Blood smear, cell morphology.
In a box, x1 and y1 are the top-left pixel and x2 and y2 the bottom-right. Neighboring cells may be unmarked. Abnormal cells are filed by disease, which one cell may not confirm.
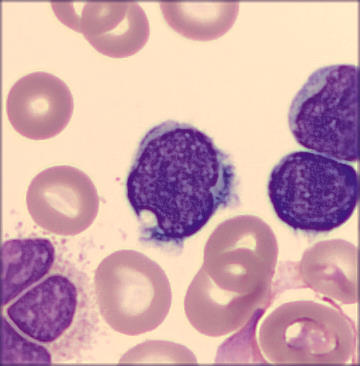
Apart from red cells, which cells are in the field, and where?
Chronic lymphocytic leukemia cell: x1=124 y1=119 x2=237 y2=252
Chronic lymphocytic leukemia cell: x1=266 y1=149 x2=358 y2=236
Chronic lymphocytic leukemia cell: x1=286 y1=63 x2=359 y2=161
3 cells are marked: chronic lymphocytic leukemia cell (3).